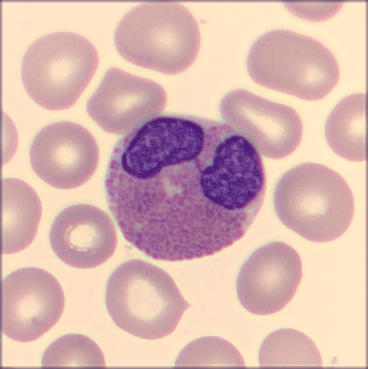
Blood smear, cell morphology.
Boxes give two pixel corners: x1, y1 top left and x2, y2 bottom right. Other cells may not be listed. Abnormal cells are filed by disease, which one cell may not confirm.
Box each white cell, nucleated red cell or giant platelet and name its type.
Eosinophil: x1=103 y1=113 x2=266 y2=262